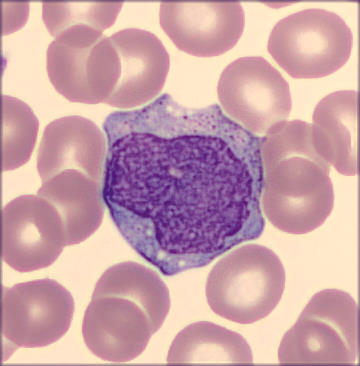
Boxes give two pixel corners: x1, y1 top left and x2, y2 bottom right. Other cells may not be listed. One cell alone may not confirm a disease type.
Blood smear, cell morphology.
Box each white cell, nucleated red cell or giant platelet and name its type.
Monocyte: x1=99 y1=92 x2=267 y2=279